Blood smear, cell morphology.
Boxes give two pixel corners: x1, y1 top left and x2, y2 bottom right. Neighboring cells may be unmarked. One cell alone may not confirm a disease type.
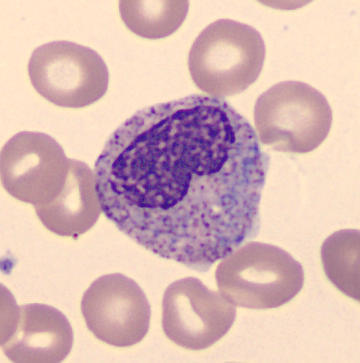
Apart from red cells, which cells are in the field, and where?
Metamyelocyte: x1=91 y1=88 x2=270 y2=271